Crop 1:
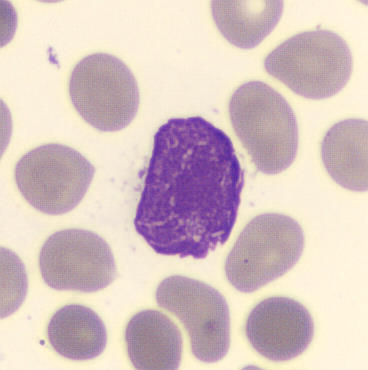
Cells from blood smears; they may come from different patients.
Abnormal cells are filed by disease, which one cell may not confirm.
Lysed cell.
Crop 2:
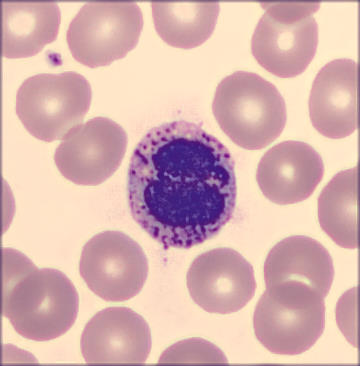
Basophil.